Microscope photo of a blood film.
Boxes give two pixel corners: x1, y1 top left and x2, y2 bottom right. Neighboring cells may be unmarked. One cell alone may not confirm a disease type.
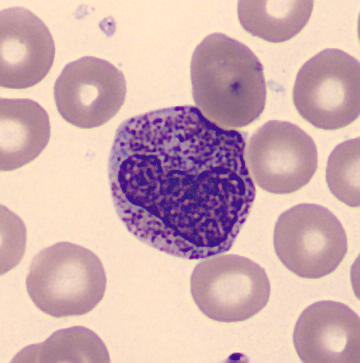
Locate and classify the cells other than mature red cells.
Metamyelocyte: x1=106 y1=104 x2=257 y2=261